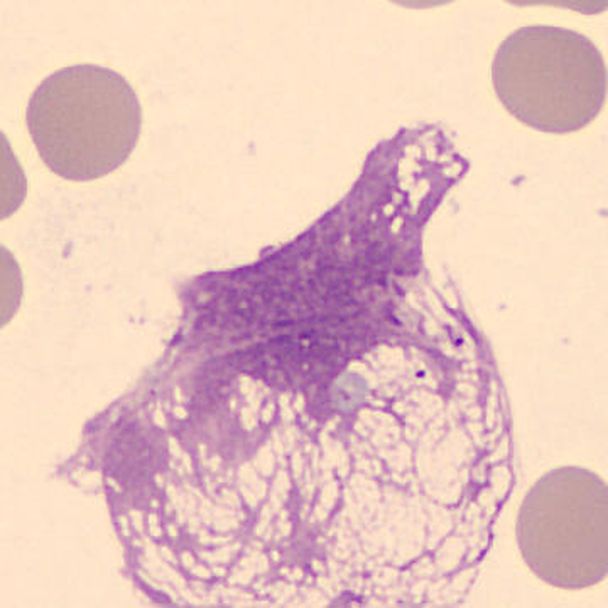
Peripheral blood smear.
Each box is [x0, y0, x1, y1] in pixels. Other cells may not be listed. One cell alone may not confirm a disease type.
Lysed cell: [70, 134, 526, 608]